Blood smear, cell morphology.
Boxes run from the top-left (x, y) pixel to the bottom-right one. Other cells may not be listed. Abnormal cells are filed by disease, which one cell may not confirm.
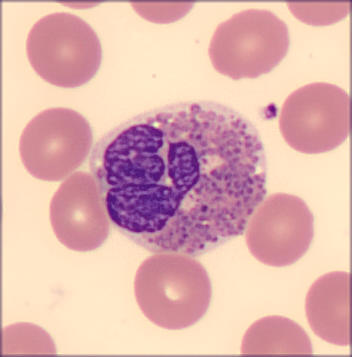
(94, 96) to (269, 257): eosinophil